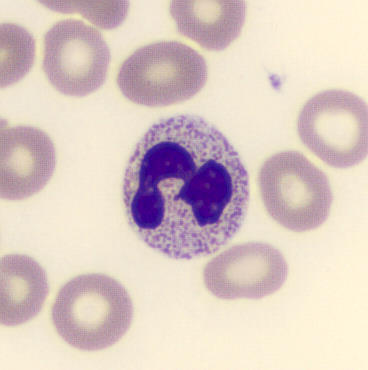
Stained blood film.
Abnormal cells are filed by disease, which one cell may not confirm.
Neutrophil.